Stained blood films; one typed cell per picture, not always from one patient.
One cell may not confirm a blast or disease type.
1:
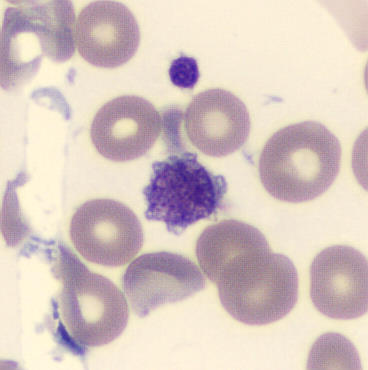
Giant platelet.
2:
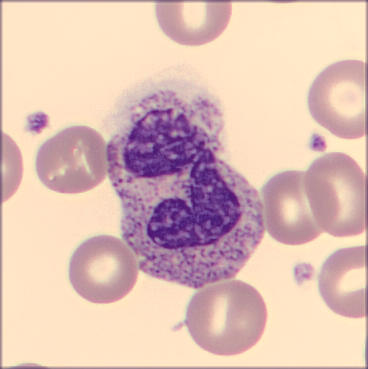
Neutrophil.